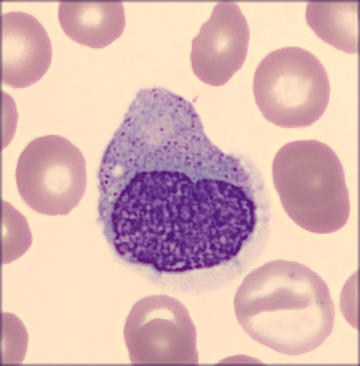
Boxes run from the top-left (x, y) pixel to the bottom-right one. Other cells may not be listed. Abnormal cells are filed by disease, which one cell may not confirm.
Blood smear, cell morphology.
(92, 84) to (265, 296): monocyte